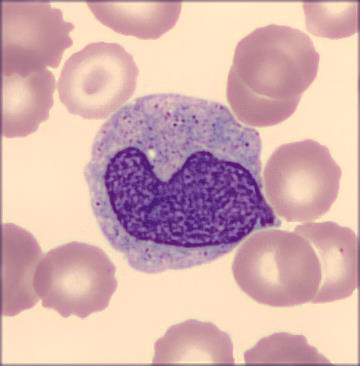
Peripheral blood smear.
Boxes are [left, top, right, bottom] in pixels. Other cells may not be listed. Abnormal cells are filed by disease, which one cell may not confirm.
Monocyte: [85, 88, 272, 277]